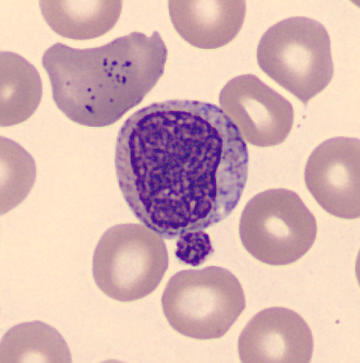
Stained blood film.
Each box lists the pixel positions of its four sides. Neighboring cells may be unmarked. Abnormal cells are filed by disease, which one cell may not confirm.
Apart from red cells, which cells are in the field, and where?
Myelocyte: left=111, top=98, right=249, bottom=239